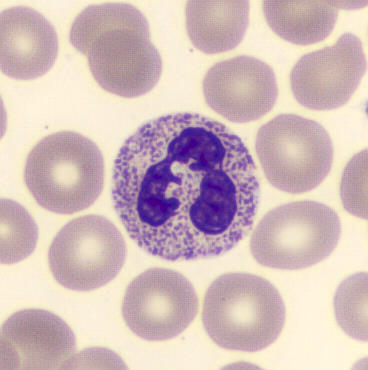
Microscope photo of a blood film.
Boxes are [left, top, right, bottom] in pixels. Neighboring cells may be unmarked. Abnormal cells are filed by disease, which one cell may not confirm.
[109, 109, 262, 262]: neutrophil